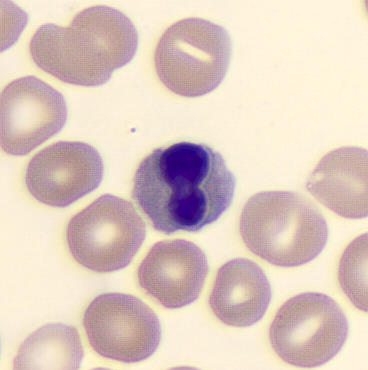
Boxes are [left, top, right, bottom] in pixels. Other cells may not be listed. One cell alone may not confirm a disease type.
Peripheral blood smear.
Erythroblast: [131, 136, 237, 235]